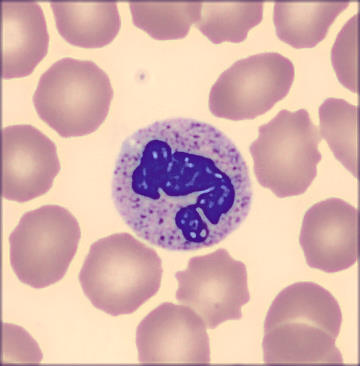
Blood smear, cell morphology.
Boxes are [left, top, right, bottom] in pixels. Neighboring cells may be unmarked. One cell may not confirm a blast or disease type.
Neutrophil: [109, 115, 253, 255]